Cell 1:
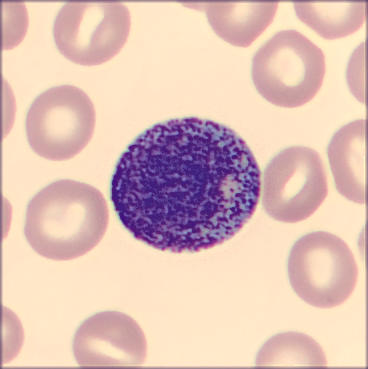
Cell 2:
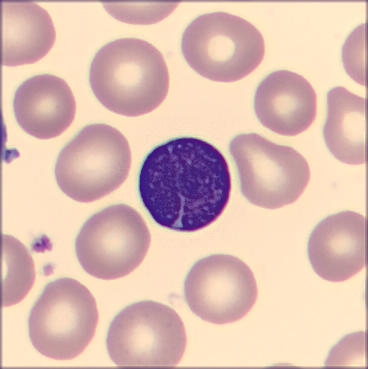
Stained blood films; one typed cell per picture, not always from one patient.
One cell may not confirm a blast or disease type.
Cell 1: myelocyte
Cell 2: follicular lymphoma cell